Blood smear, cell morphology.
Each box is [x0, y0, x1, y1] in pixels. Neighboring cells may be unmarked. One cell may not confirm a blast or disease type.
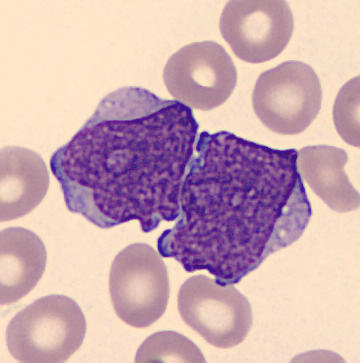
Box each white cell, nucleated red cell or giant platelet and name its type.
Lymphoblast: [48, 85, 198, 228]
Lymphoblast: [153, 129, 310, 284]